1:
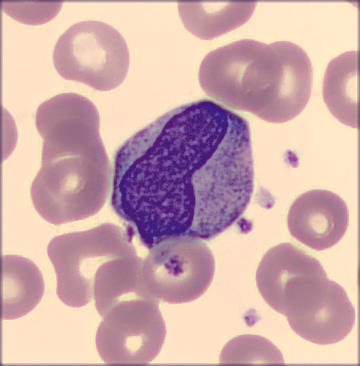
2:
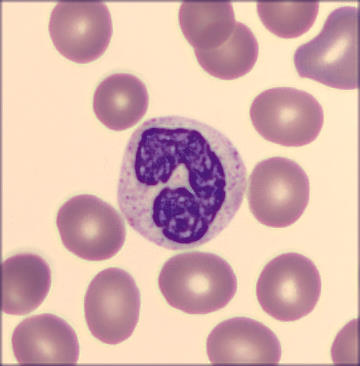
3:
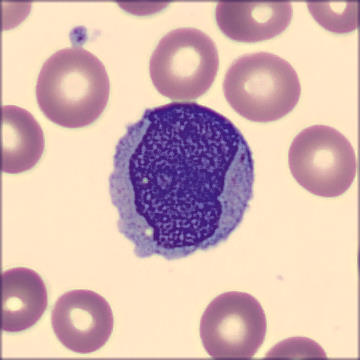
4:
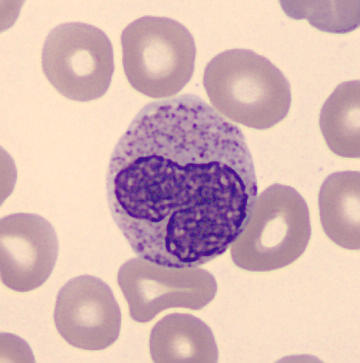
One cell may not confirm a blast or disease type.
Separate pictures from peripheral blood smears.
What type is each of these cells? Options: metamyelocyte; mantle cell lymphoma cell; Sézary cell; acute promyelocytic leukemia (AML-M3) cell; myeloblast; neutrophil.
1: metamyelocyte
2: neutrophil
3: acute promyelocytic leukemia (AML-M3) cell
4: metamyelocyte